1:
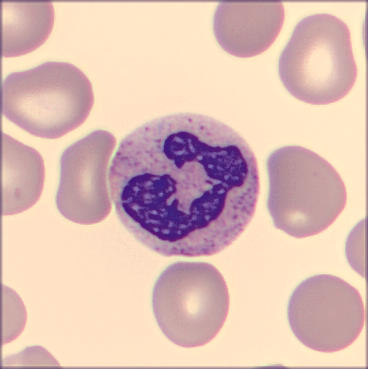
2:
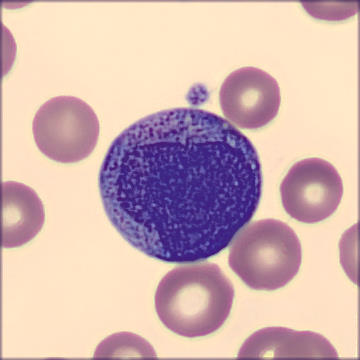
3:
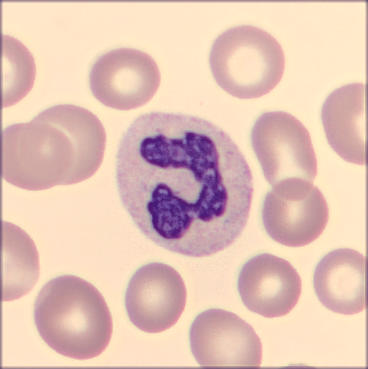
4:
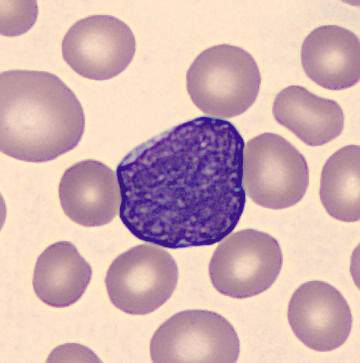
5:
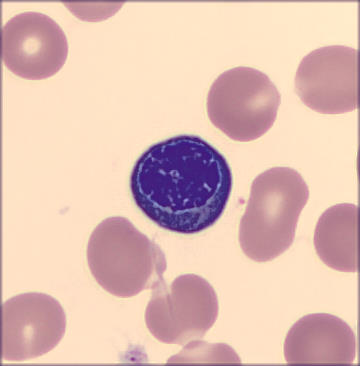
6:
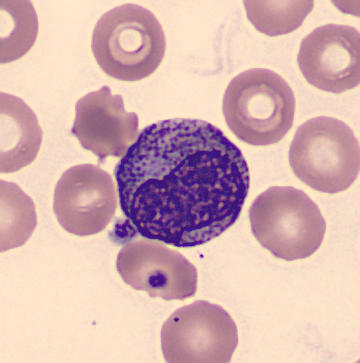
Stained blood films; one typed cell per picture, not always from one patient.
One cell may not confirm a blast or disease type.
1: neutrophil
2: acute promyelocytic leukemia (AML-M3) cell
3: neutrophil
4: lymphoblast
5: erythroblast
6: metamyelocyte